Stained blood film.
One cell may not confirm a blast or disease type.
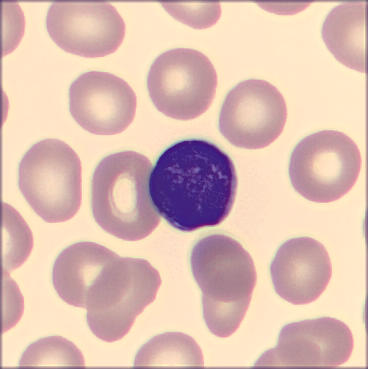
The cell is a chronic lymphocytic leukemia cell.